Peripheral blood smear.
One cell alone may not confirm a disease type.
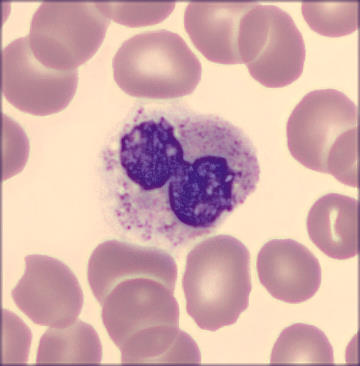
This is a neutrophil.